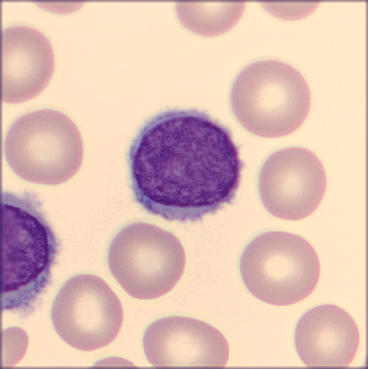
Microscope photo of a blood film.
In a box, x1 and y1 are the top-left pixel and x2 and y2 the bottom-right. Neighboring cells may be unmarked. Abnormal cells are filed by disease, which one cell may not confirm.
Marginal zone lymphoma cell: x1=125 y1=106 x2=243 y2=222